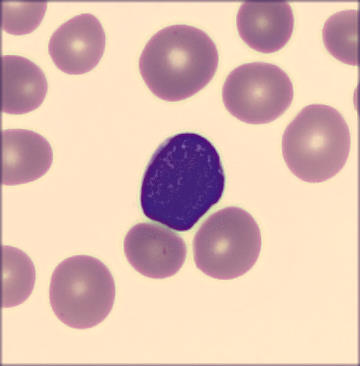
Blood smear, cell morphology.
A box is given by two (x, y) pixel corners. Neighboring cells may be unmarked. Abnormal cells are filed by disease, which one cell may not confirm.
Follicular lymphoma cell: (139, 130)-(225, 230)